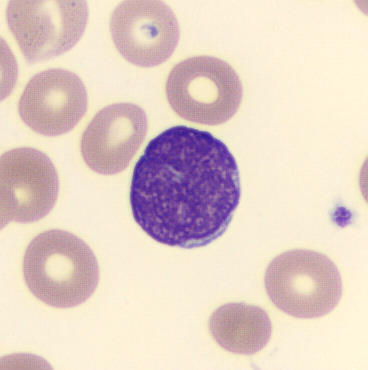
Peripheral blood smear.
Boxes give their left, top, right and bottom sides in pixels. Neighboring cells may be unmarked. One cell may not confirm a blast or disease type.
Mantle cell lymphoma cell: left=128, top=123, right=244, bottom=252